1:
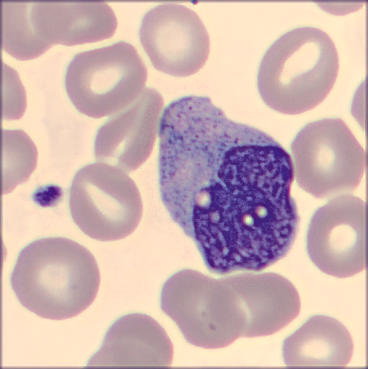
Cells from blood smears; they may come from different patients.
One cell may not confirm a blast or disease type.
Monocyte.
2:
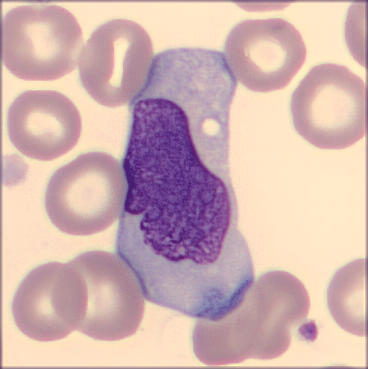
Hyperbasophilic/activated lymphocyte.
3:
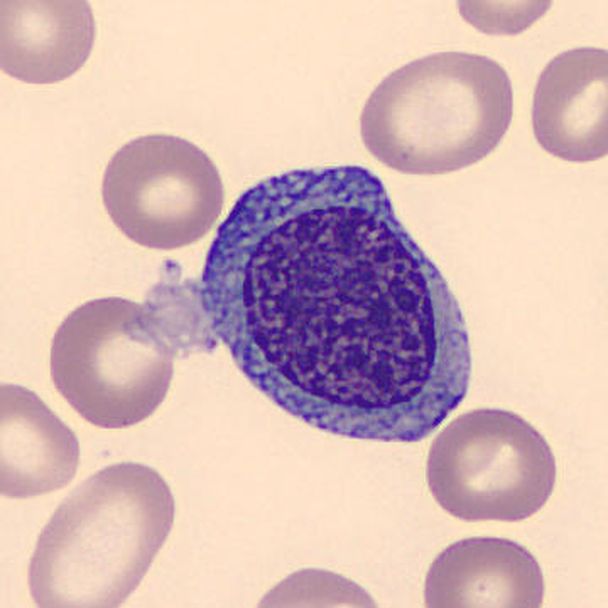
Monoblast.
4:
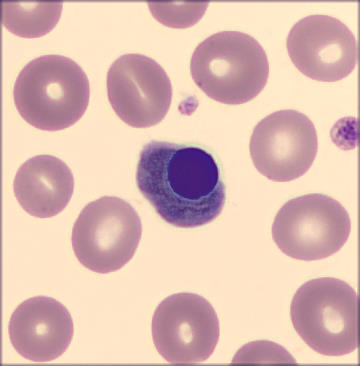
Erythroblast.
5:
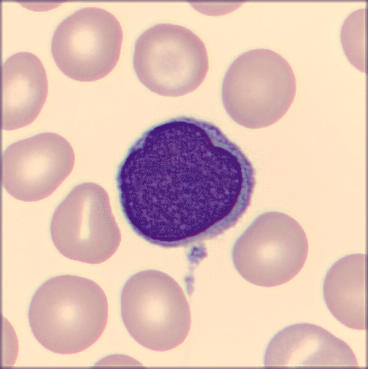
Sézary cell.
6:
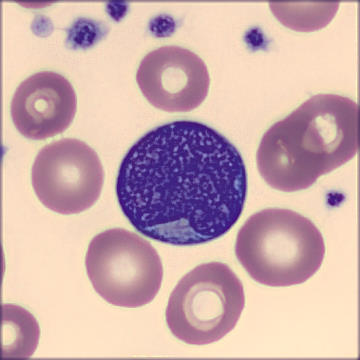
Undifferentiated blast.